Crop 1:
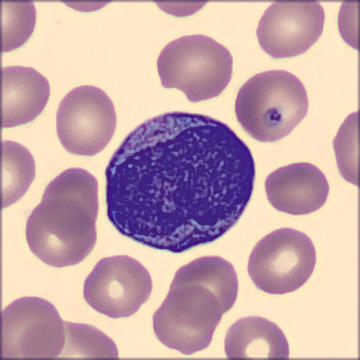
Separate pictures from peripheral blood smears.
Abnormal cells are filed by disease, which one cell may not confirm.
Acute promyelocytic leukemia (AML-M3) cell.
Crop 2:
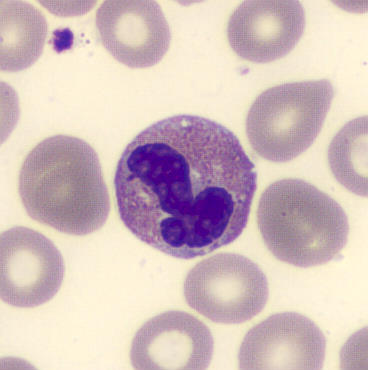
Eosinophil.
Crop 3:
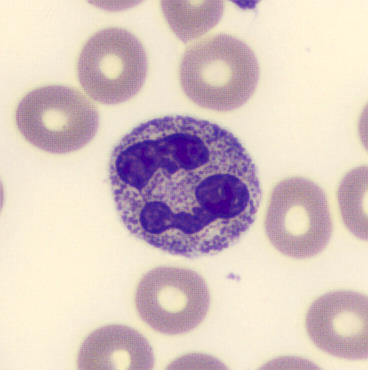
Neutrophil.
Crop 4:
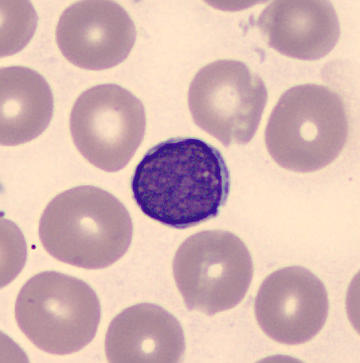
Chronic lymphocytic leukemia cell.